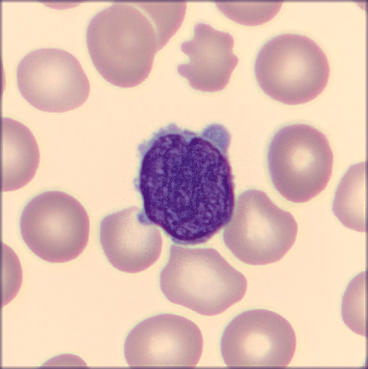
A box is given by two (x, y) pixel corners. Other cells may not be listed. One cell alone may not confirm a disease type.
Stained blood film.
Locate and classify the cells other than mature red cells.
Sézary cell: (134, 121)-(235, 245)